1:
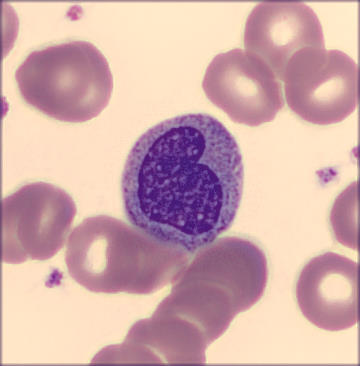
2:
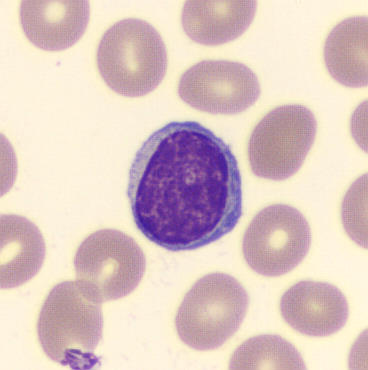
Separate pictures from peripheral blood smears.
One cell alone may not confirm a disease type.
1: metamyelocyte
2: chronic lymphocytic leukemia cell